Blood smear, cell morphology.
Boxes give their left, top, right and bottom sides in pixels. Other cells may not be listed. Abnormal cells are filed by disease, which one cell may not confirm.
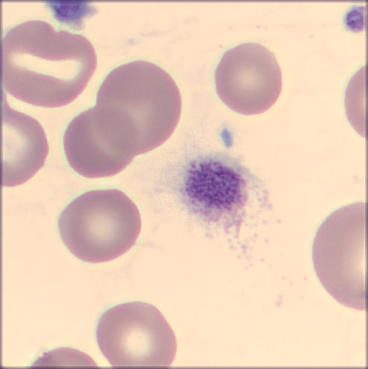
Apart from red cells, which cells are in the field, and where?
Giant platelet: left=177, top=155, right=248, bottom=228